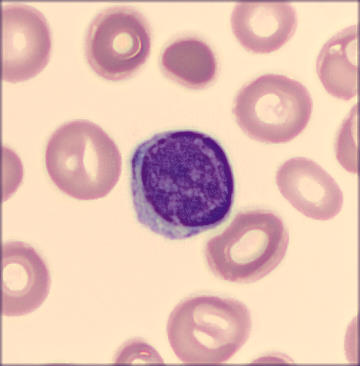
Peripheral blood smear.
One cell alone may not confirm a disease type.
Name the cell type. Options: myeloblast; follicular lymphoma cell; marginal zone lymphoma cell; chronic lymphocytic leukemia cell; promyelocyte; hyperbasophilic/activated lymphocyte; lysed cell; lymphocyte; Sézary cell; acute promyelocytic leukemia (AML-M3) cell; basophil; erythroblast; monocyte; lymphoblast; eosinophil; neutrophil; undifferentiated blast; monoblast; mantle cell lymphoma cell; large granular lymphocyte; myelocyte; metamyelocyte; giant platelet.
Chronic lymphocytic leukemia cell.